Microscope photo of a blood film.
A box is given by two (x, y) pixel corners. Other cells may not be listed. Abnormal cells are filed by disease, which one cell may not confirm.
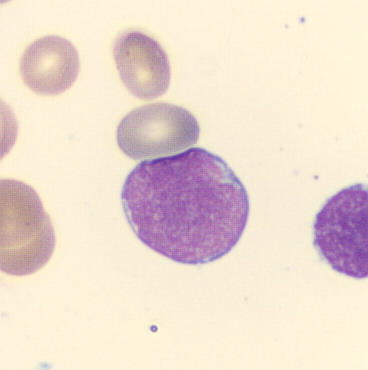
Lymphoblast: (118, 144)-(253, 269)